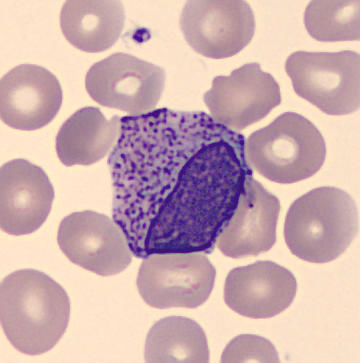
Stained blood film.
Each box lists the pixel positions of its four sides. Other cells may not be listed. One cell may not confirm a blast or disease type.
Myelocyte: left=105, top=103, right=252, bottom=256